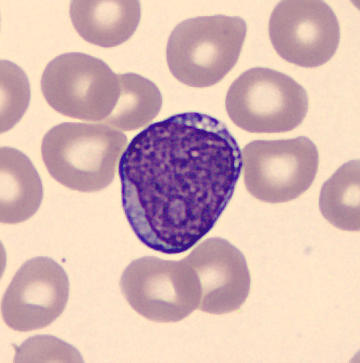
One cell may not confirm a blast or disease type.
Stained blood film.
Lymphoblast.